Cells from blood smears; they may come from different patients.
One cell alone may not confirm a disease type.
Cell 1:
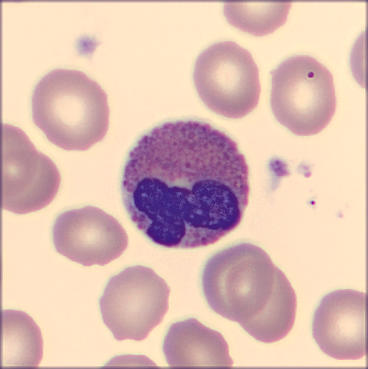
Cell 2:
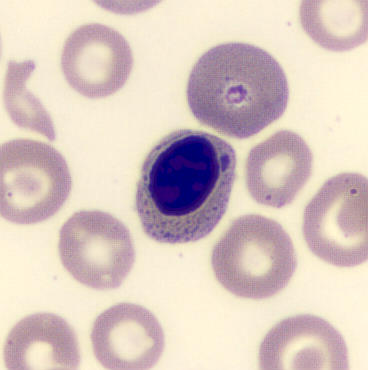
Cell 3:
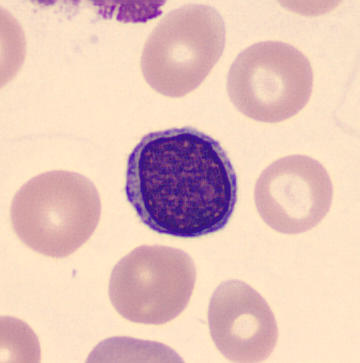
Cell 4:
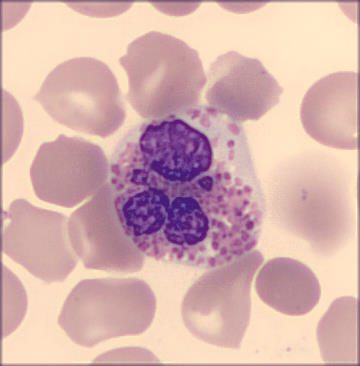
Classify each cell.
Cell 1: eosinophil
Cell 2: erythroblast
Cell 3: marginal zone lymphoma cell
Cell 4: eosinophil